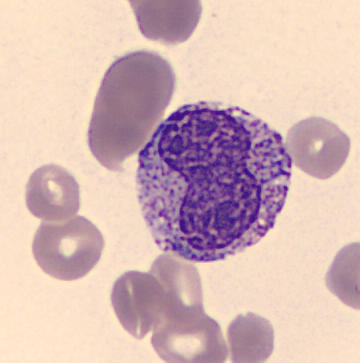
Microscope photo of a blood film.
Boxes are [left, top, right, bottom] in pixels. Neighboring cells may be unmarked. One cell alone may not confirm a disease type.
Metamyelocyte: [134, 98, 292, 265]